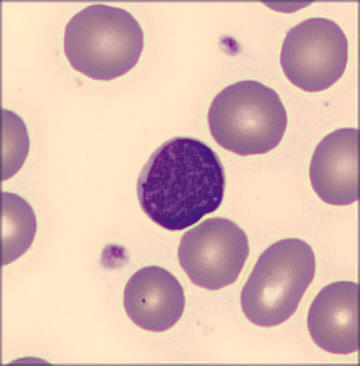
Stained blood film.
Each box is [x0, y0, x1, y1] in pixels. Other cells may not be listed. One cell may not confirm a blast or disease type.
[135, 134, 226, 231]: follicular lymphoma cell